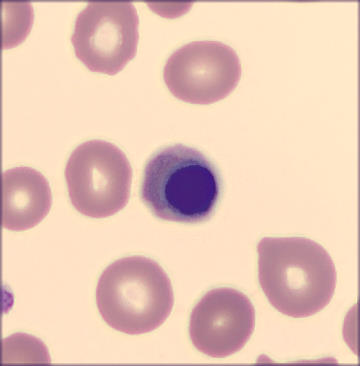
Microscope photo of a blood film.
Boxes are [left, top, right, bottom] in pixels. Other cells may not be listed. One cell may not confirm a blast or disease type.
Erythroblast: [139, 144, 223, 224]